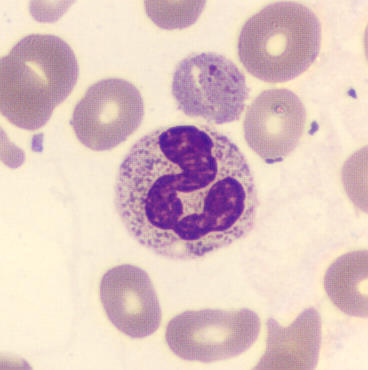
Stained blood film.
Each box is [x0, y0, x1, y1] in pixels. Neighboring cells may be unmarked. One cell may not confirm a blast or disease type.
Neutrophil: [113, 122, 259, 262]